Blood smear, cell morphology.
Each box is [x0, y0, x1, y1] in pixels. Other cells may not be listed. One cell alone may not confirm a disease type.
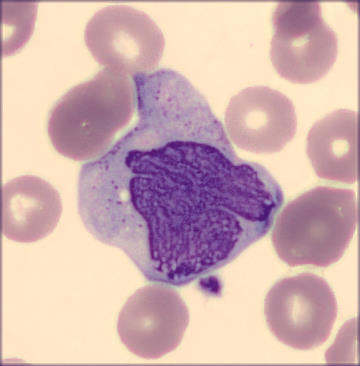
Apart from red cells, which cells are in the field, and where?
Monocyte: [78, 68, 281, 289]